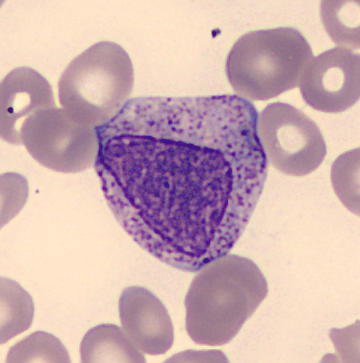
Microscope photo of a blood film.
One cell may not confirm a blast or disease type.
Myelocyte.